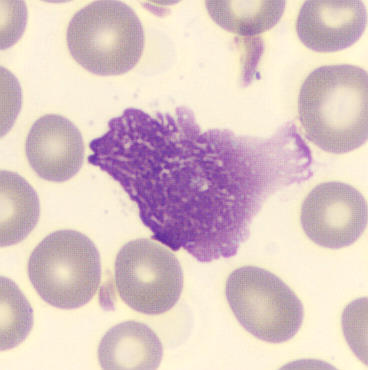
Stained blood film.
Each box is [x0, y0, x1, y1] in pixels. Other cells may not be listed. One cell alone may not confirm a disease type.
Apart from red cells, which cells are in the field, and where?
Lysed cell: [84, 102, 304, 262]